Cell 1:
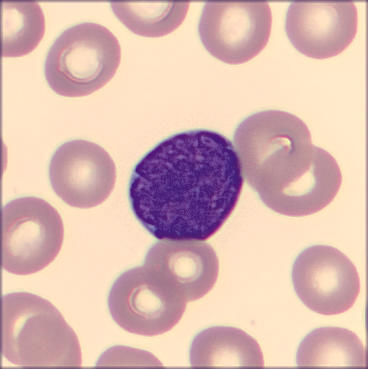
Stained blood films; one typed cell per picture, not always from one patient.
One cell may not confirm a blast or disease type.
Lymphoblast.
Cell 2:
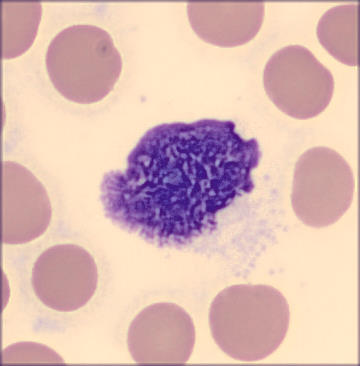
Lysed cell.
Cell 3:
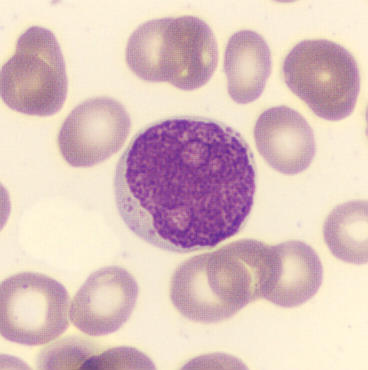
Lymphoblast.